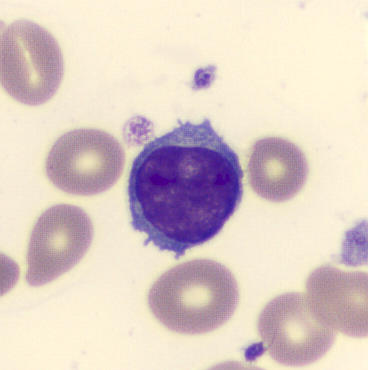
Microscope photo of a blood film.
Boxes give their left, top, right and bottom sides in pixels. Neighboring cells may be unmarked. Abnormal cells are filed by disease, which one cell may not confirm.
Lymphocyte: left=124, top=119, right=245, bottom=257